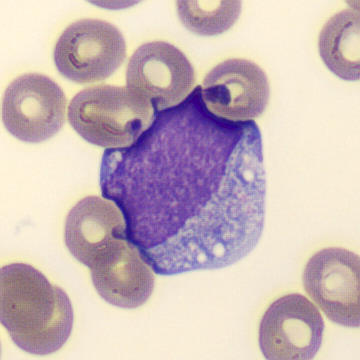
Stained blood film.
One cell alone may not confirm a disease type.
This is an acute promyelocytic leukemia (AML-M3) cell.